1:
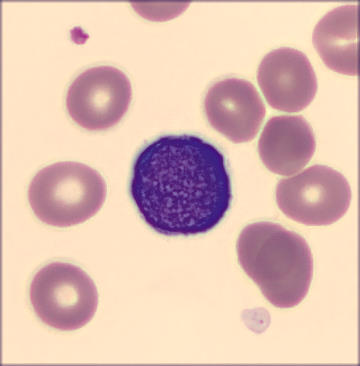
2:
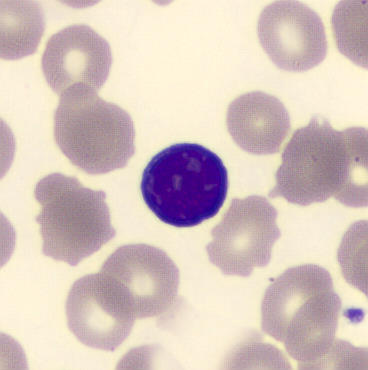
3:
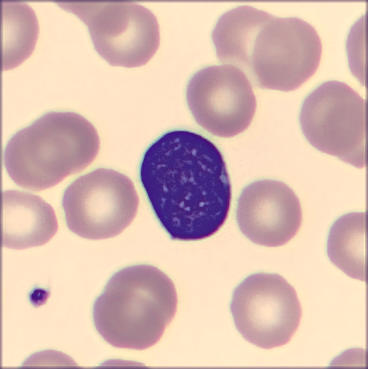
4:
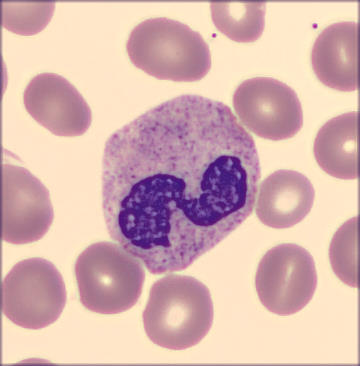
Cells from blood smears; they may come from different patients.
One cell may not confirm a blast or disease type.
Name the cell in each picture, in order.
1: lymphoblast
2: chronic lymphocytic leukemia cell
3: lymphoblast
4: neutrophil